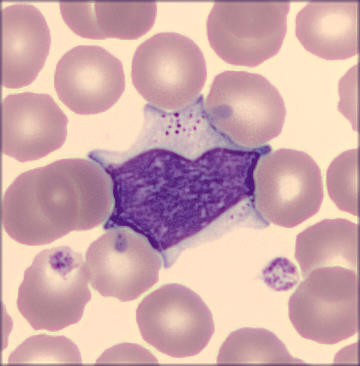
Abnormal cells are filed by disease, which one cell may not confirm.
Stained blood film.
Large granular lymphocyte.